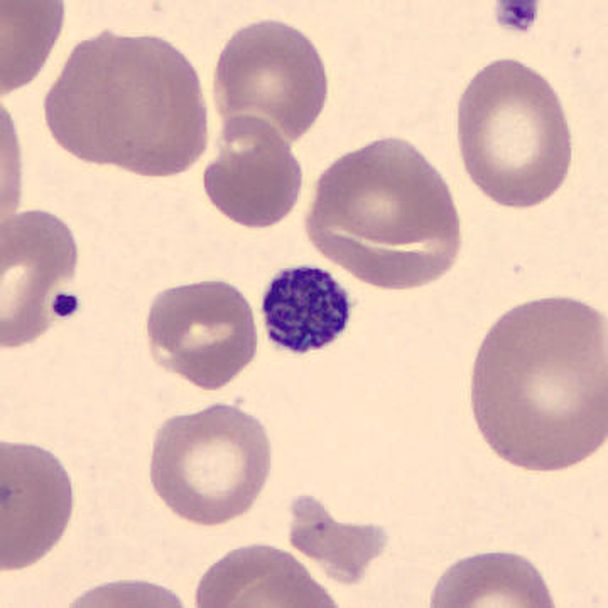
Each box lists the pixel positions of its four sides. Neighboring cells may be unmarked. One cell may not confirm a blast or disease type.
Peripheral blood smear.
Giant platelet: left=258, top=256, right=350, bottom=360